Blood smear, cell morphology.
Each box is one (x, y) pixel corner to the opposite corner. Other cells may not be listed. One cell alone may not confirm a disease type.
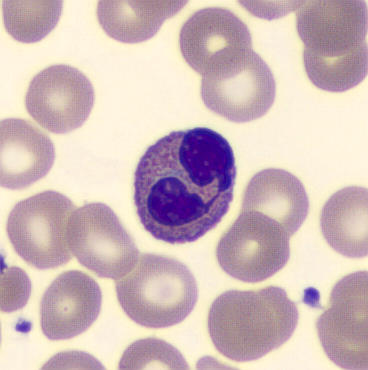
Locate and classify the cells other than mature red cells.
Eosinophil: (132, 123) to (239, 245)